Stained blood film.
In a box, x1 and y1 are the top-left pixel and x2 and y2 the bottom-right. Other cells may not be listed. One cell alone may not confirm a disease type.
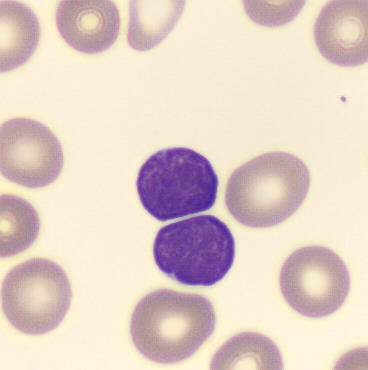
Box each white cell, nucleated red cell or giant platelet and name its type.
Follicular lymphoma cell: x1=133 y1=142 x2=219 y2=220
Follicular lymphoma cell: x1=150 y1=212 x2=236 y2=287